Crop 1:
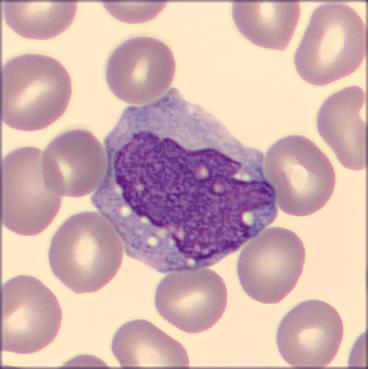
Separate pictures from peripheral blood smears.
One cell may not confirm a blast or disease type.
Monocyte.
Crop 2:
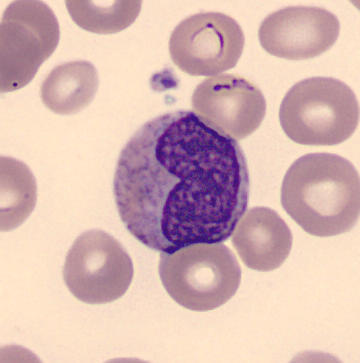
Metamyelocyte.
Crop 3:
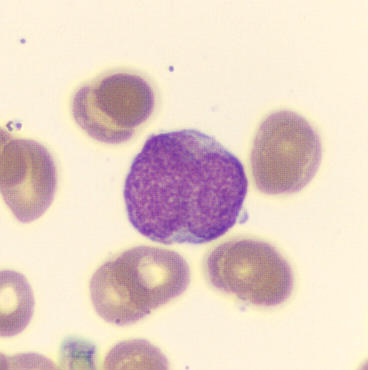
Acute promyelocytic leukemia (AML-M3) cell.